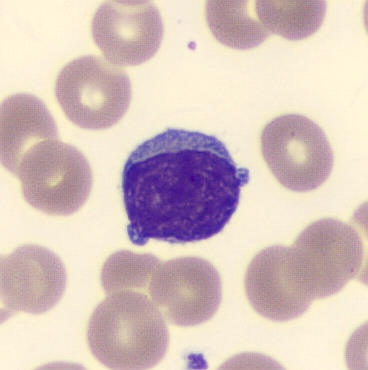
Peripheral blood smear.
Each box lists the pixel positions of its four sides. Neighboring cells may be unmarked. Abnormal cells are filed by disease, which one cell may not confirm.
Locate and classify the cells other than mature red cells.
Marginal zone lymphoma cell: left=118, top=123, right=244, bottom=248